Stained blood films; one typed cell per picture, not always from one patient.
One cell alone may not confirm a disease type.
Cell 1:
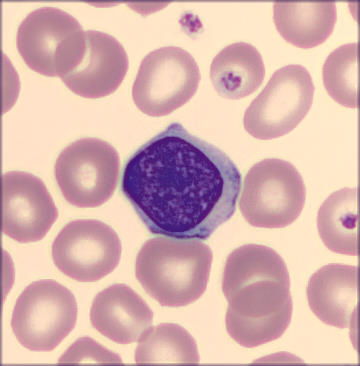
Lymphocyte.
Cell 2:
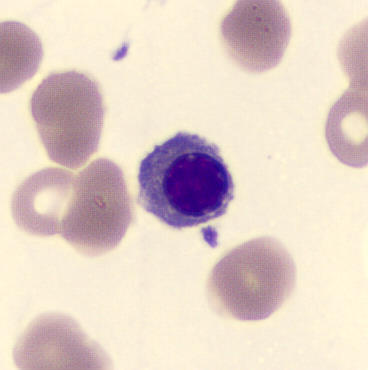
Erythroblast.
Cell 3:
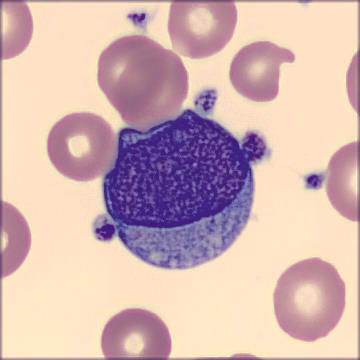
Myeloblast.